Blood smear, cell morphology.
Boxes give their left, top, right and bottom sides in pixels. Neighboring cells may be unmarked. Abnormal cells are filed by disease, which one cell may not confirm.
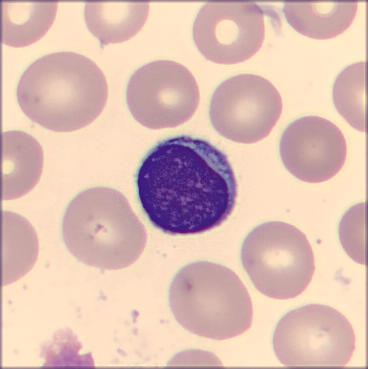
left=133, top=132, right=238, bottom=236: chronic lymphocytic leukemia cell